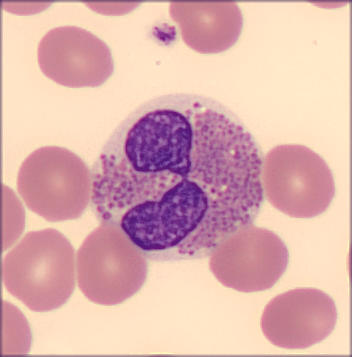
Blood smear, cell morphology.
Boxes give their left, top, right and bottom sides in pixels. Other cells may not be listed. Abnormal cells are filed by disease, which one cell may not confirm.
Eosinophil: left=90, top=91, right=265, bottom=264